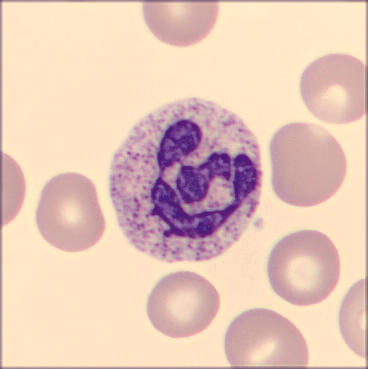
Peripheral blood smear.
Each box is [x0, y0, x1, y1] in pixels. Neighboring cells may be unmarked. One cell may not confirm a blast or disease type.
Neutrophil: [106, 96, 264, 263]